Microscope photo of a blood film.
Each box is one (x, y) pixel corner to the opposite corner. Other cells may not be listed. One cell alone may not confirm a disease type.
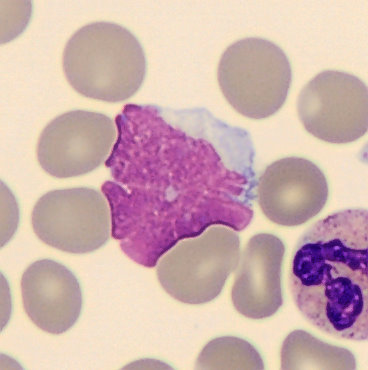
Lysed cell: (100, 101) to (258, 269)
Neutrophil: (288, 208) to (368, 343)